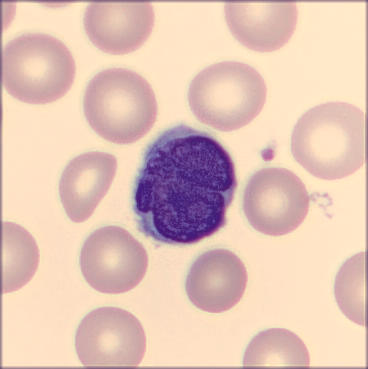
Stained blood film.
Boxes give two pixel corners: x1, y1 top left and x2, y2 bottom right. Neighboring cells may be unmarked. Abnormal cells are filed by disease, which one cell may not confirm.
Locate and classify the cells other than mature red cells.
Sézary cell: x1=130 y1=123 x2=237 y2=246